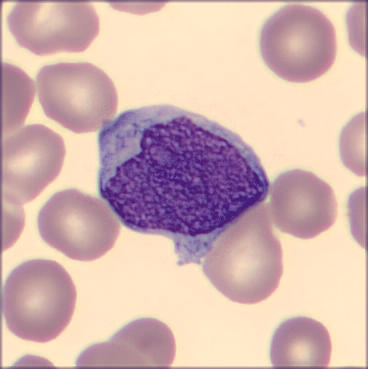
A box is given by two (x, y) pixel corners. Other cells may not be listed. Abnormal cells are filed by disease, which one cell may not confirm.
Stained blood film.
Myeloblast: (96, 100)-(267, 267)